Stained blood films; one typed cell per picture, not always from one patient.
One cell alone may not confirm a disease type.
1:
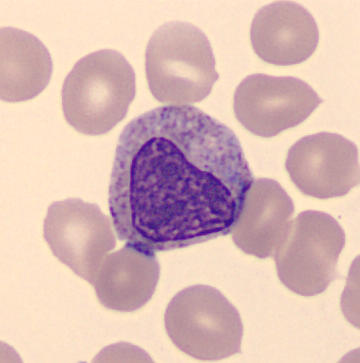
Myelocyte.
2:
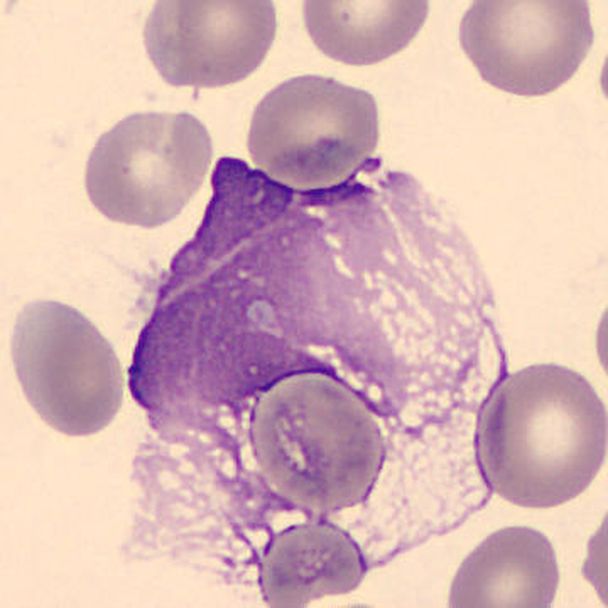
Lysed cell.